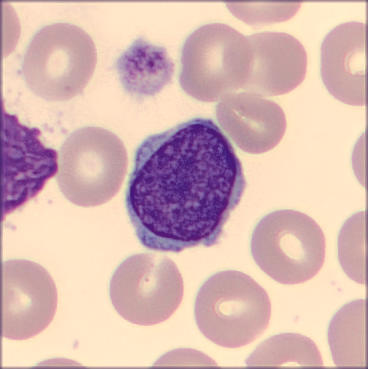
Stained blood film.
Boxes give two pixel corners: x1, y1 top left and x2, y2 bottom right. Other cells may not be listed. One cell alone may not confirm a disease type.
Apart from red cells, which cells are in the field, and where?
Chronic lymphocytic leukemia cell: x1=123 y1=118 x2=246 y2=253